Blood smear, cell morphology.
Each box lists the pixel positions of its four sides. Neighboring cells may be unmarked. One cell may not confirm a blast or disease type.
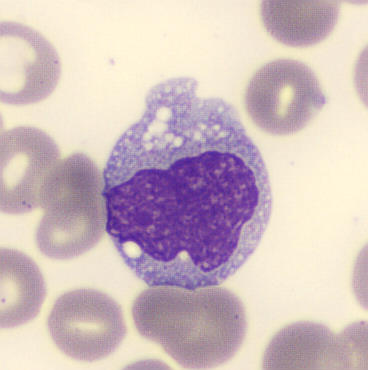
Monocyte: left=97, top=75, right=275, bottom=294